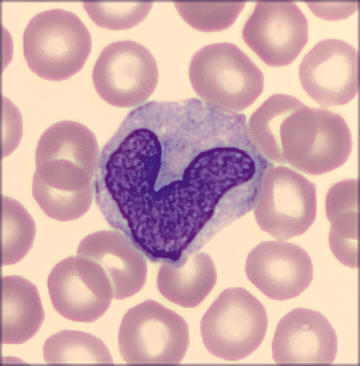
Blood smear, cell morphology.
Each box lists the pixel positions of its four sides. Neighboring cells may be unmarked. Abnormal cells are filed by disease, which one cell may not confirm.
left=94, top=96, right=268, bottom=264: monocyte